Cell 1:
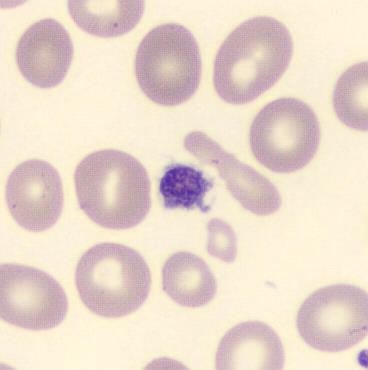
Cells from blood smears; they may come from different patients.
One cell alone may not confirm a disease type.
Giant platelet.
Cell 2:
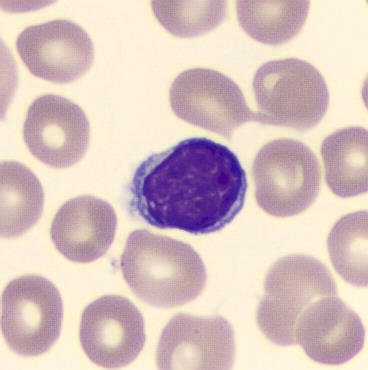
Marginal zone lymphoma cell.
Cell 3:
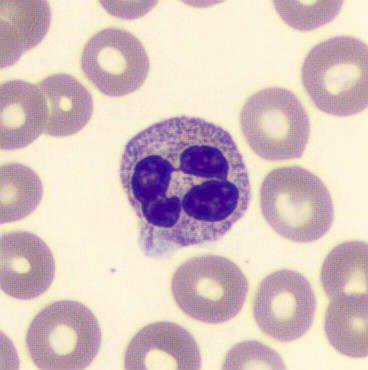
Neutrophil.
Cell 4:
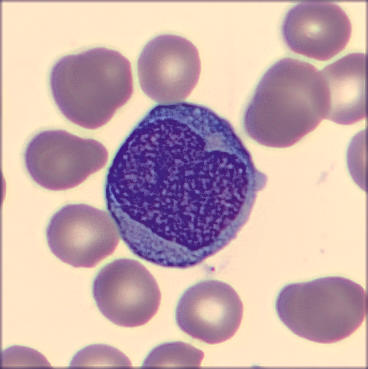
Lymphoblast.